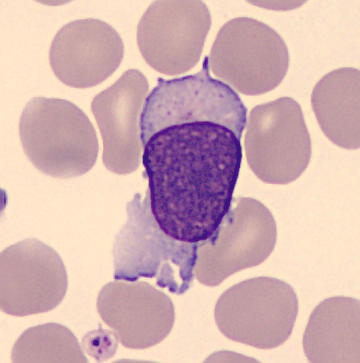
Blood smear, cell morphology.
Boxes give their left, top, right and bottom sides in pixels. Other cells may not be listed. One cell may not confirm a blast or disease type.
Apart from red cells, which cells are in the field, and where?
Large granular lymphocyte: left=137, top=67, right=249, bottom=242